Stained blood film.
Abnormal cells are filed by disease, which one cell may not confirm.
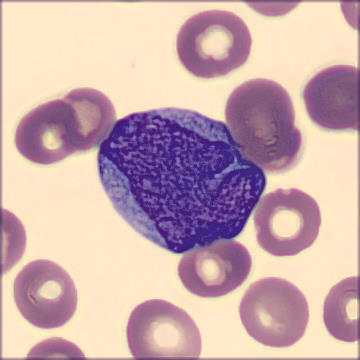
Acute promyelocytic leukemia (AML-M3) cell.